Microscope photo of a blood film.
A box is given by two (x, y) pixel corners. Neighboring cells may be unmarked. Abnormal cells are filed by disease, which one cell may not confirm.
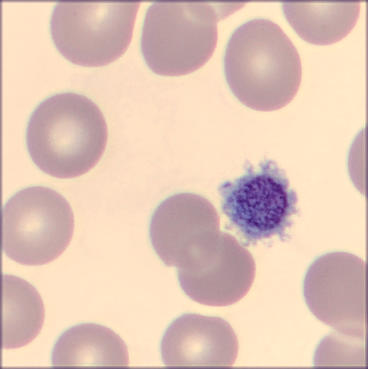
Giant platelet: (217, 159)-(299, 242)